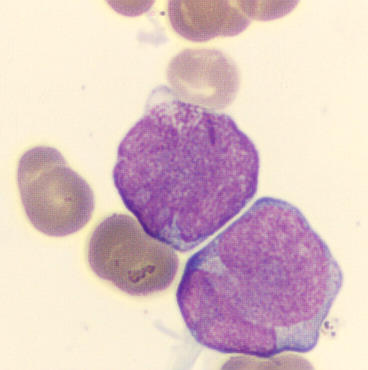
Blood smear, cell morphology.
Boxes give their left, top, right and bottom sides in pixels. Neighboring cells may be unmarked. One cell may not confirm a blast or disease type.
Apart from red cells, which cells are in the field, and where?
Acute promyelocytic leukemia (AML-M3) cell: left=110, top=95, right=263, bottom=253
Acute promyelocytic leukemia (AML-M3) cell: left=175, top=195, right=343, bottom=361